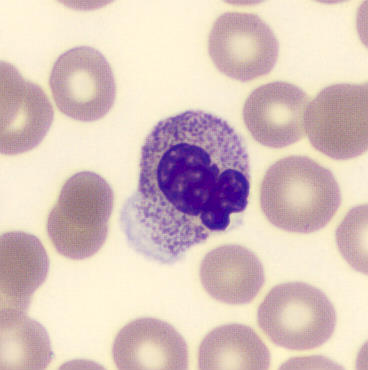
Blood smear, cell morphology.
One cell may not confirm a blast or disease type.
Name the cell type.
Neutrophil.